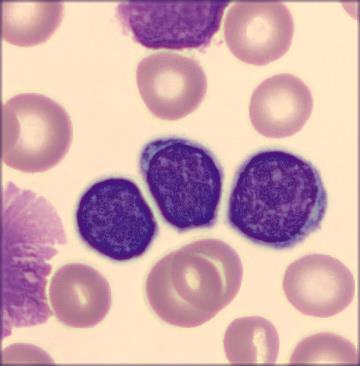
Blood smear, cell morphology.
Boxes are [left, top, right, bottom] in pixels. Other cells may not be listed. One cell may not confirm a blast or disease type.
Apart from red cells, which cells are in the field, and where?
3 cells are marked: chronic lymphocytic leukemia cell (3).
Chronic lymphocytic leukemia cell: [71, 173, 158, 261]
Chronic lymphocytic leukemia cell: [138, 133, 224, 231]
Chronic lymphocytic leukemia cell: [226, 145, 328, 249]